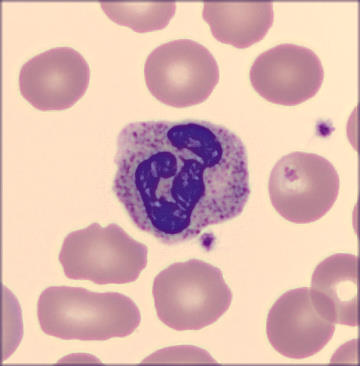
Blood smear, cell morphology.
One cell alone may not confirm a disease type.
Neutrophil.